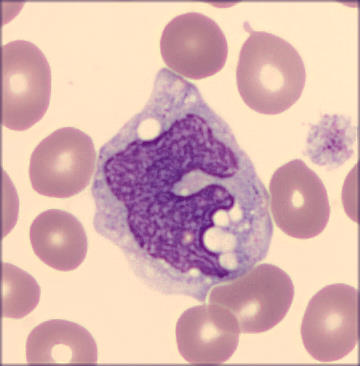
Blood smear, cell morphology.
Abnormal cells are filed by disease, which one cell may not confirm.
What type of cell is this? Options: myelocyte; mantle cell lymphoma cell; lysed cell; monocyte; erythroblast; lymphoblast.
This is a monocyte.